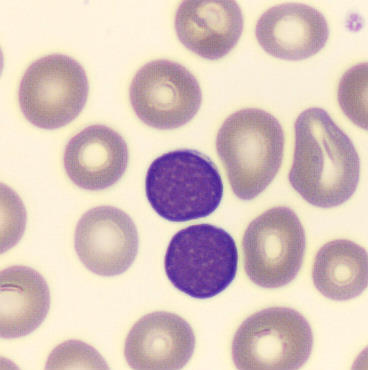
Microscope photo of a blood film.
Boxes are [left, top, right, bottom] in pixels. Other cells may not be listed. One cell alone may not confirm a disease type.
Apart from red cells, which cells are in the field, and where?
Follicular lymphoma cell: [142, 142, 223, 222]
Follicular lymphoma cell: [160, 221, 239, 299]